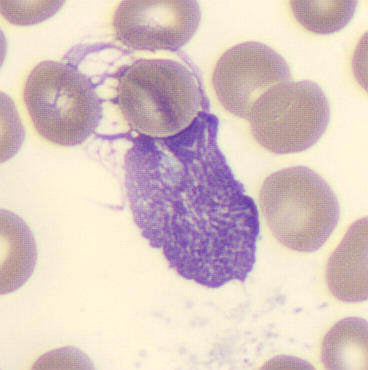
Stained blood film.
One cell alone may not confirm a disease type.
Lysed cell.